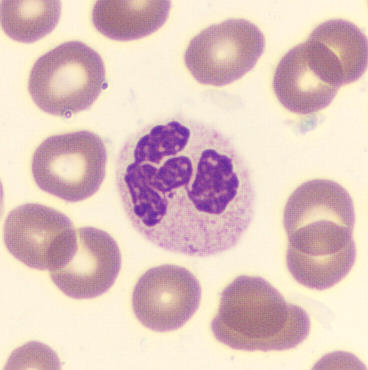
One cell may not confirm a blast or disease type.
Peripheral blood smear.
This is a neutrophil.